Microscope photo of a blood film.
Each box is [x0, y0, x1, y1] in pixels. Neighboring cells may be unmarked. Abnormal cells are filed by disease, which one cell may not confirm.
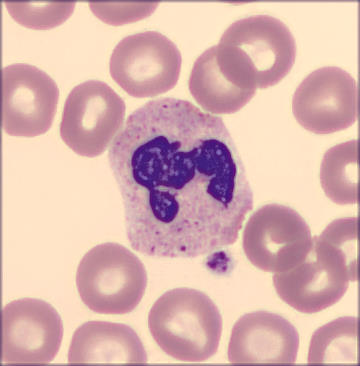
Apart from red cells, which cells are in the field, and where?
Neutrophil: [108, 97, 253, 260]